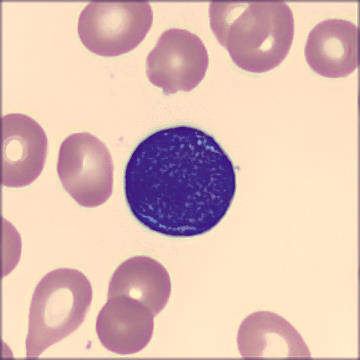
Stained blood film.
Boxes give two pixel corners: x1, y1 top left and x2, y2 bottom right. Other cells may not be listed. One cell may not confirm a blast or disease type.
Acute promyelocytic leukemia (AML-M3) cell: x1=123 y1=121 x2=237 y2=241